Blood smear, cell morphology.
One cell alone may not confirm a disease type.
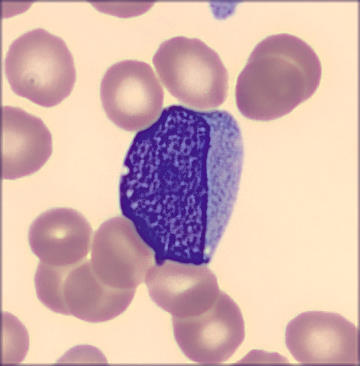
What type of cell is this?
Myeloblast.